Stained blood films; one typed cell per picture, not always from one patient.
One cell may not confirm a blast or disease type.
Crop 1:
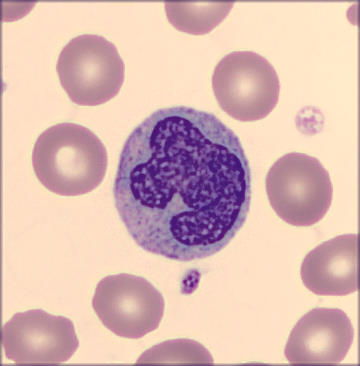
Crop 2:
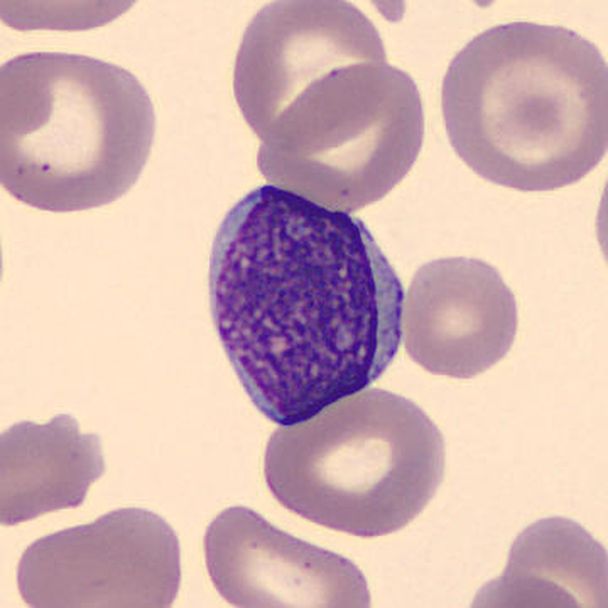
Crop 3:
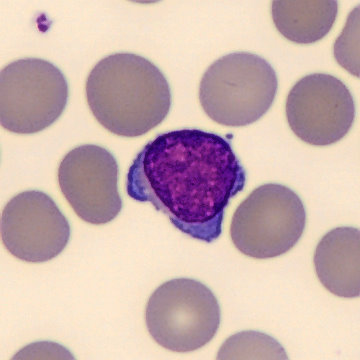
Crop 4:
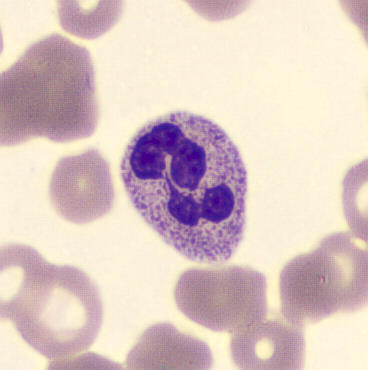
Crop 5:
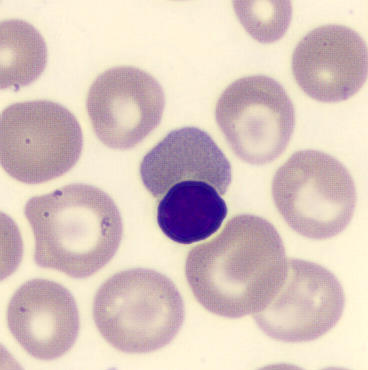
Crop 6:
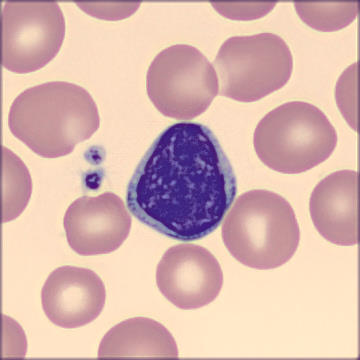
Crop 1: monocyte
Crop 2: undifferentiated blast
Crop 3: lymphocyte
Crop 4: neutrophil
Crop 5: erythroblast
Crop 6: chronic lymphocytic leukemia cell